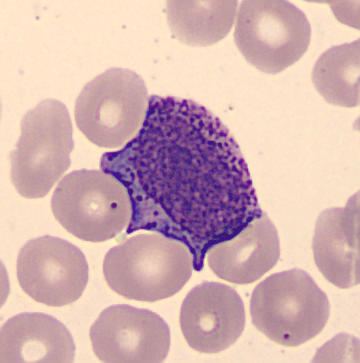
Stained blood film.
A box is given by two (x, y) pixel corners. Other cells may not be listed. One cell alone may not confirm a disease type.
(100, 93)-(258, 265): promyelocyte